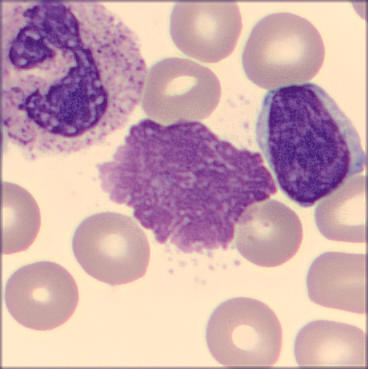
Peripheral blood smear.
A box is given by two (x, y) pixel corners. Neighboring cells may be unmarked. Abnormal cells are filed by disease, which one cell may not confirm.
(0, 2)-(139, 111): neutrophil
(98, 113)-(274, 250): lysed cell
(238, 73)-(349, 199): marginal zone lymphoma cell
3 cells are marked: neutrophil (1), lysed cell (1) and marginal zone lymphoma cell (1).